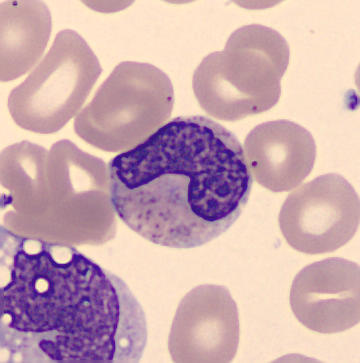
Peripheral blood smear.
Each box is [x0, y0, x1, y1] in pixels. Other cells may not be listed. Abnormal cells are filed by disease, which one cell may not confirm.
[106, 114, 253, 252]: metamyelocyte